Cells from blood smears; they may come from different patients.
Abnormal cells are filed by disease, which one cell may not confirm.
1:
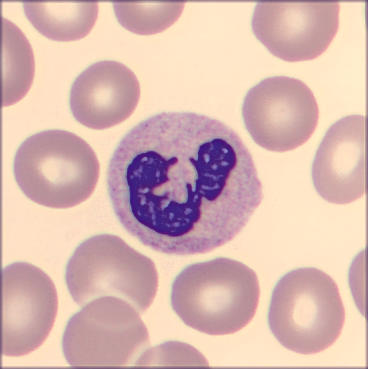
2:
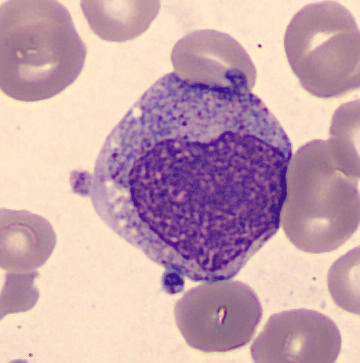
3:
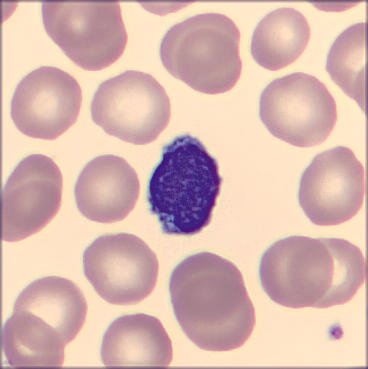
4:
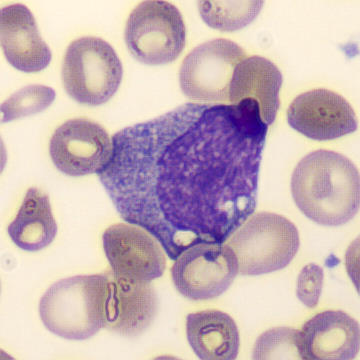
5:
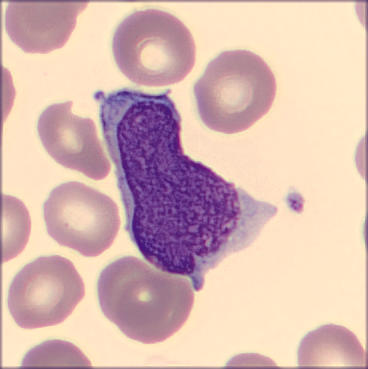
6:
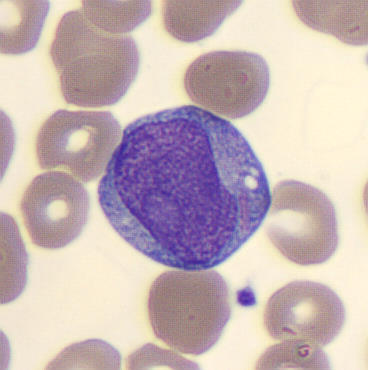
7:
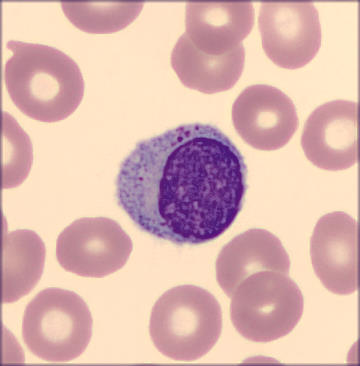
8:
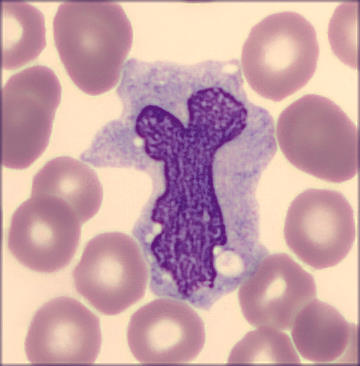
1: neutrophil
2: promyelocyte
3: lymphocyte
4: promyelocyte
5: undifferentiated blast
6: myeloblast
7: large granular lymphocyte
8: monocyte